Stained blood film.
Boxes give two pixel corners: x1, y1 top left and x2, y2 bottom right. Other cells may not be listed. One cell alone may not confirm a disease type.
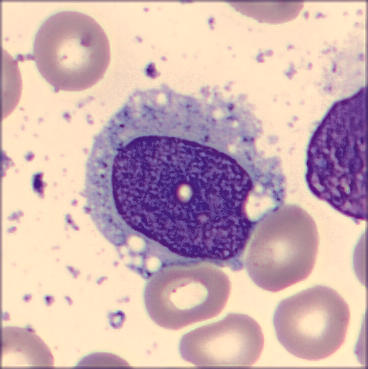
Monoblast: x1=82 y1=85 x2=281 y2=277